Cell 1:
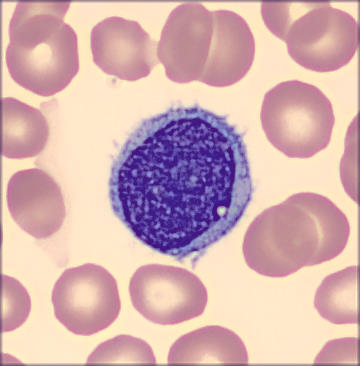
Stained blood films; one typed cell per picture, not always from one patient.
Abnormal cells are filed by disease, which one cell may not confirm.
Marginal zone lymphoma cell.
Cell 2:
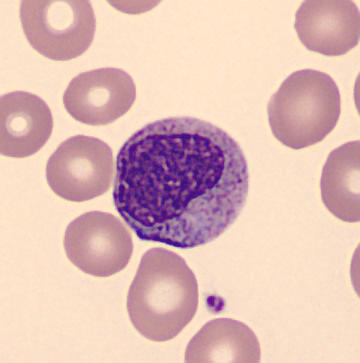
Myelocyte.